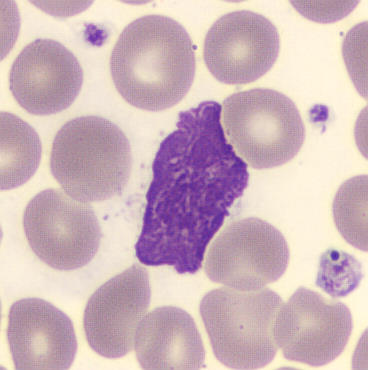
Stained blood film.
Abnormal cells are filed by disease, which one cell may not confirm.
The cell is a lysed cell.